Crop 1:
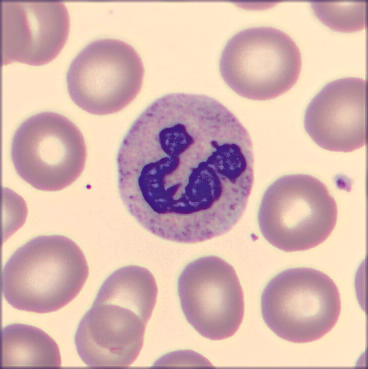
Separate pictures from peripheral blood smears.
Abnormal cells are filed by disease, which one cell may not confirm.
Neutrophil.
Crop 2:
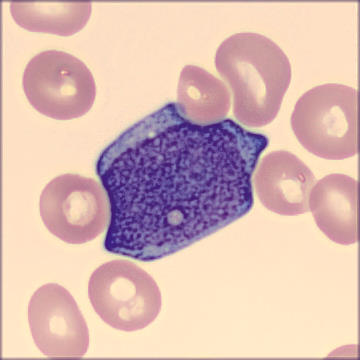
Undifferentiated blast.
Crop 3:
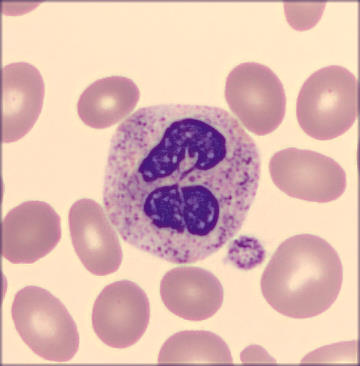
Neutrophil.